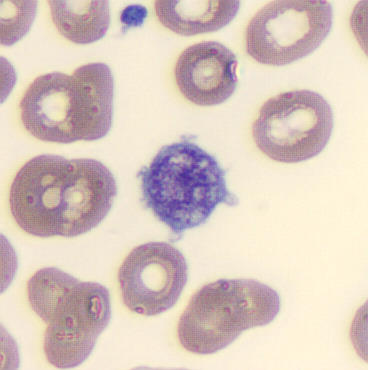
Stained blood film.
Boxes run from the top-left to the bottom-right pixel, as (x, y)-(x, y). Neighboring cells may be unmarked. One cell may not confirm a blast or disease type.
(135, 134)-(237, 235): giant platelet